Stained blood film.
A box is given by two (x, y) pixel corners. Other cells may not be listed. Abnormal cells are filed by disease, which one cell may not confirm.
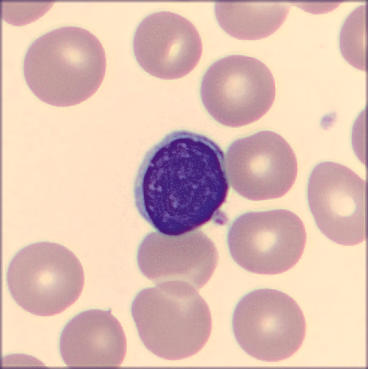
(132, 127)-(228, 235): lymphocyte